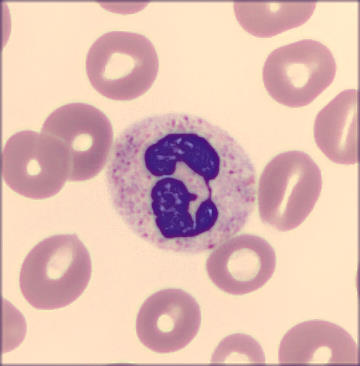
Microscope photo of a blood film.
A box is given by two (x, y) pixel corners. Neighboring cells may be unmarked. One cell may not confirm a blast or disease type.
(106, 111)-(255, 257): neutrophil